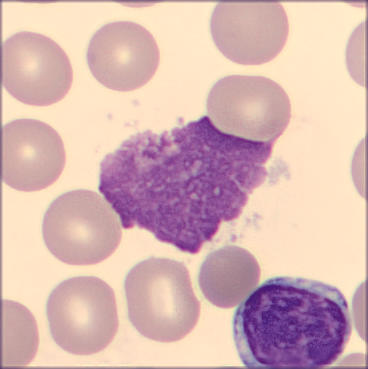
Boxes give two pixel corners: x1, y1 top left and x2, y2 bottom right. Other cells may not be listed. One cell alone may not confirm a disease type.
Microscope photo of a blood film.
Lysed cell: x1=96 y1=116 x2=268 y2=254
Chronic lymphocytic leukemia cell: x1=228 y1=254 x2=347 y2=369